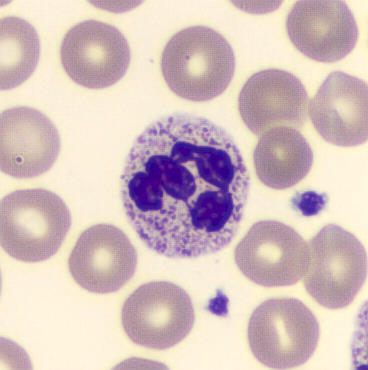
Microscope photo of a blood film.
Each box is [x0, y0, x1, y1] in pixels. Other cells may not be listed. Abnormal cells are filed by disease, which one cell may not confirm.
[118, 109, 253, 259]: neutrophil
[347, 282, 368, 369]: neutrophil